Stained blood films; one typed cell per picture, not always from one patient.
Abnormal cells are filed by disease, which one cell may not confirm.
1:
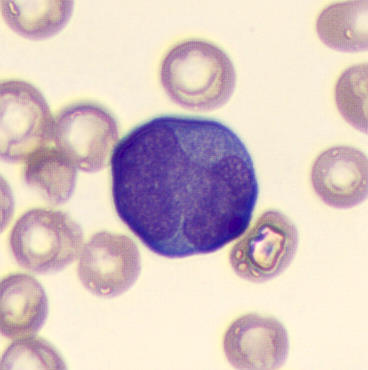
Acute promyelocytic leukemia (AML-M3) cell.
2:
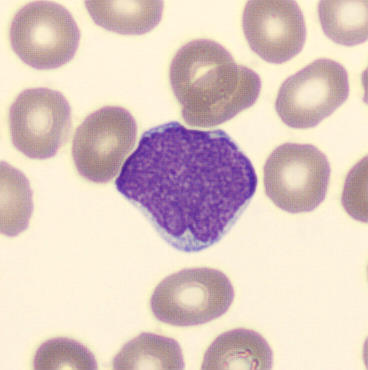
Myeloblast.